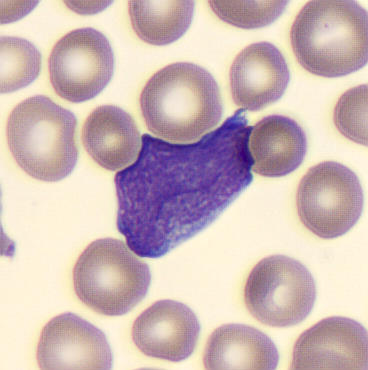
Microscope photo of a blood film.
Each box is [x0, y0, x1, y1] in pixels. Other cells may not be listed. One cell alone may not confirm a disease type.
Myeloblast: [111, 113, 260, 262]